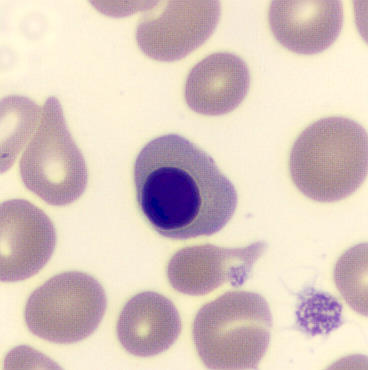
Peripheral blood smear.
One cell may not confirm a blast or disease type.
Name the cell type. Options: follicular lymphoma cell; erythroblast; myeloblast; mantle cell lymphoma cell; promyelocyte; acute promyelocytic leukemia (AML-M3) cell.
This is an erythroblast.